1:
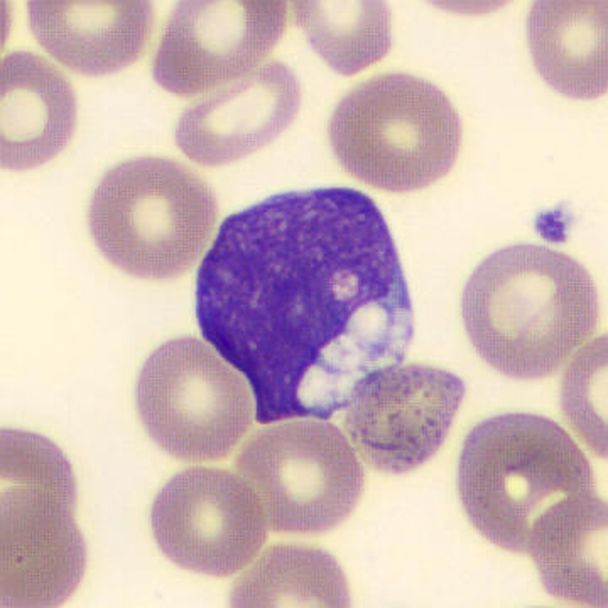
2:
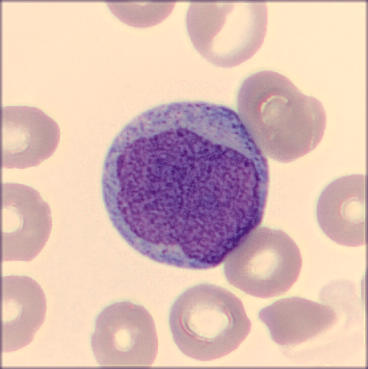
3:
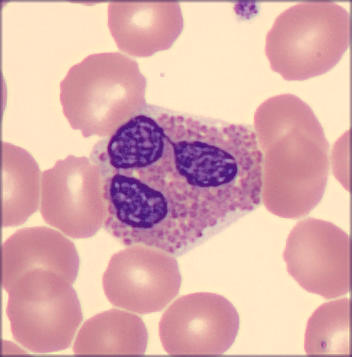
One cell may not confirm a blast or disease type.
Cells from blood smears; they may come from different patients.
1: undifferentiated blast
2: monoblast
3: eosinophil